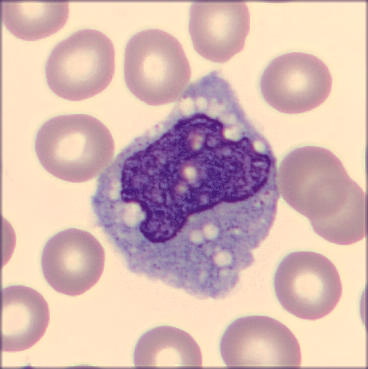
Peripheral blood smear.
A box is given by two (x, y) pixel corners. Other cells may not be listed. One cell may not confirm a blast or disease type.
Monocyte: (90, 65)-(282, 305)